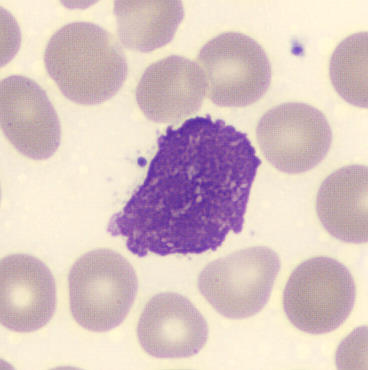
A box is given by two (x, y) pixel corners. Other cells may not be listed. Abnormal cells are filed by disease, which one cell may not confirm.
Blood smear, cell morphology.
(106, 113)-(263, 261): lysed cell